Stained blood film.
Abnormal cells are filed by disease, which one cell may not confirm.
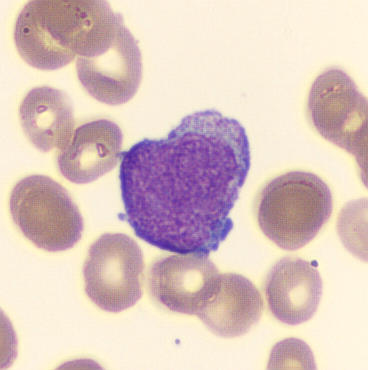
Acute promyelocytic leukemia (AML-M3) cell.